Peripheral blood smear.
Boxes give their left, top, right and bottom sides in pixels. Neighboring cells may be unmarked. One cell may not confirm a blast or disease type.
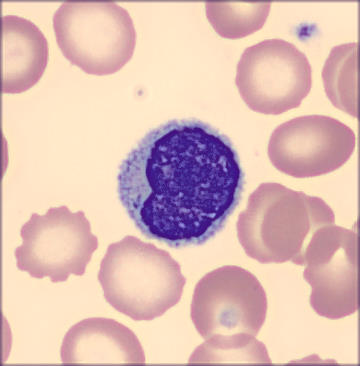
Follicular lymphoma cell: left=116, top=114, right=244, bottom=250